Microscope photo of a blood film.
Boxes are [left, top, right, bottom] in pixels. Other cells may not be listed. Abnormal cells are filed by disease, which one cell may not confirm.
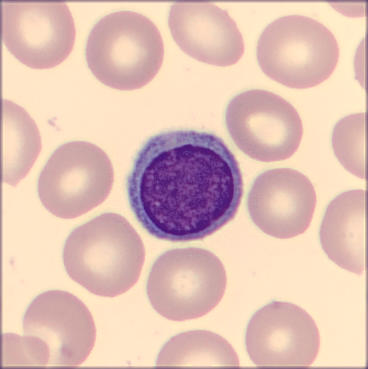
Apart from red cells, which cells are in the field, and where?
Lymphocyte: [127, 126, 243, 241]